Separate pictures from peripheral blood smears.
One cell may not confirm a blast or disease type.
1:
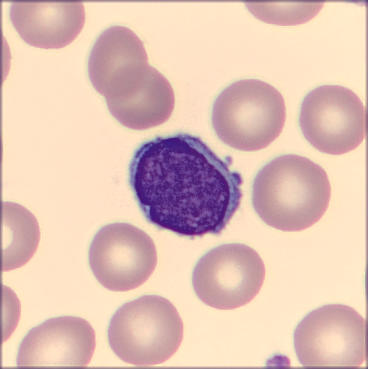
Lymphocyte.
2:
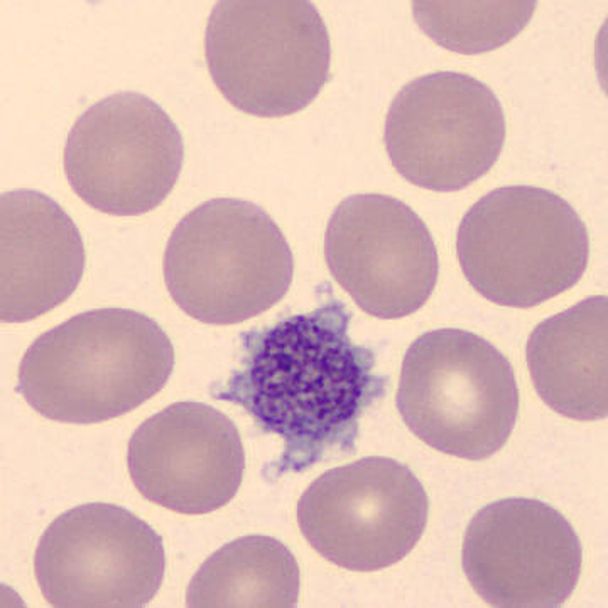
Giant platelet.